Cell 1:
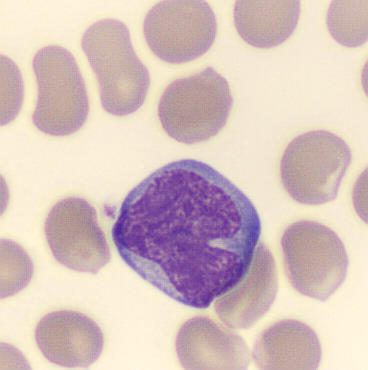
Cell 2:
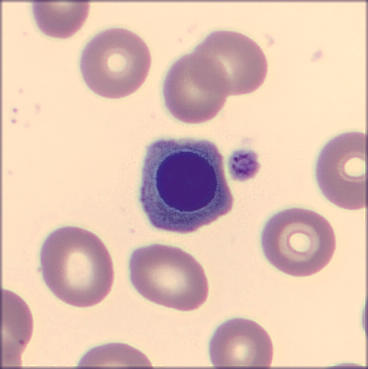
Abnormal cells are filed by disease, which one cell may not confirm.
Separate pictures from peripheral blood smears.
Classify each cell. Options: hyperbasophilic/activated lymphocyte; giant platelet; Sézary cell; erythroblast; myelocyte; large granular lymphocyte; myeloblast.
Cell 1: hyperbasophilic/activated lymphocyte
Cell 2: erythroblast